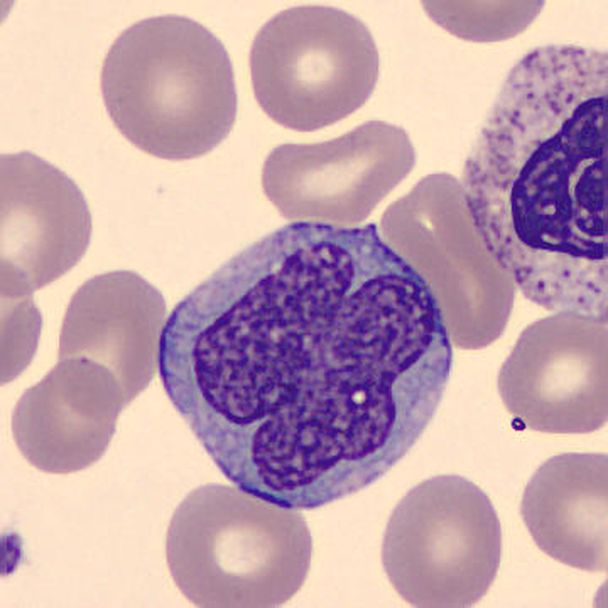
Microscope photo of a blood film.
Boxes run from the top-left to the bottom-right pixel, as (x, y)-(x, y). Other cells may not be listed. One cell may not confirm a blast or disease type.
Monocyte: (156, 219)-(458, 515)